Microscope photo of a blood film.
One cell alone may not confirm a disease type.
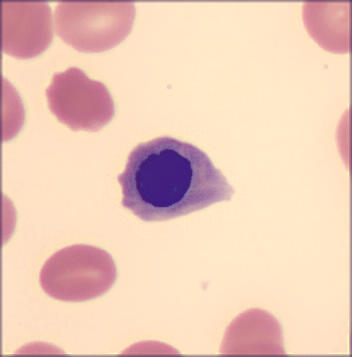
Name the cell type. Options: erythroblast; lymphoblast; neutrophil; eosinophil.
The cell is an erythroblast.